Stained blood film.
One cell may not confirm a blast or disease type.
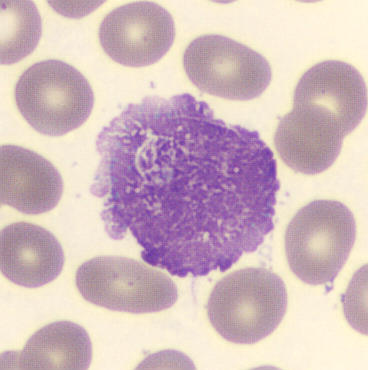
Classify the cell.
Lysed cell.